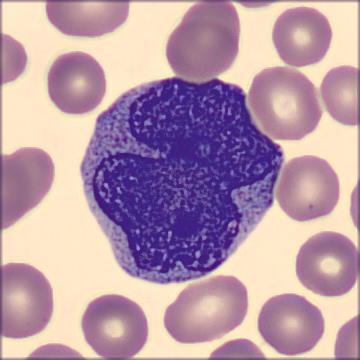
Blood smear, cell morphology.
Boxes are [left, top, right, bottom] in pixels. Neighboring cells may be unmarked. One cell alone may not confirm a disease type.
Acute promyelocytic leukemia (AML-M3) cell: [80, 73, 282, 285]